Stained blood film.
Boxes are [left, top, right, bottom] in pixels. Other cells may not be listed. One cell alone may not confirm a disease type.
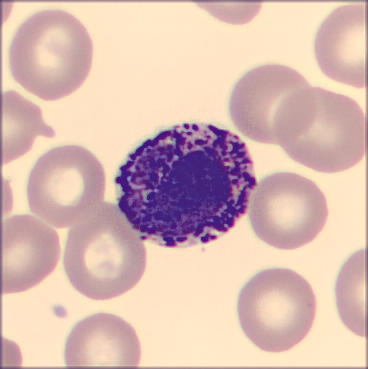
Basophil: [113, 120, 257, 250]